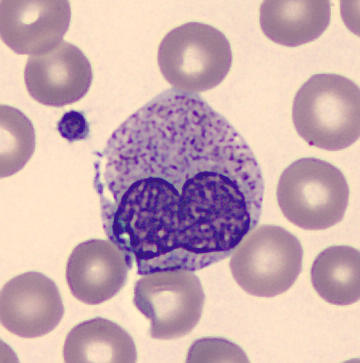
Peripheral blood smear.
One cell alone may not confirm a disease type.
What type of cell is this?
This is a metamyelocyte.